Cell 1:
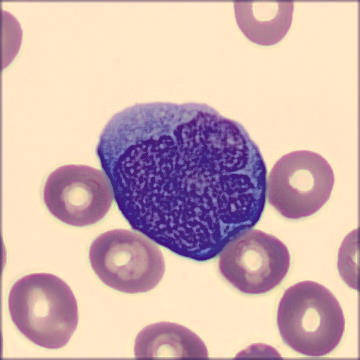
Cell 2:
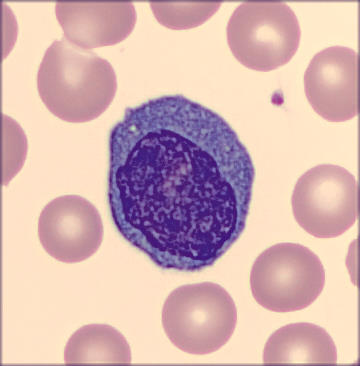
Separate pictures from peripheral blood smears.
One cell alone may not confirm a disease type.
Cell 1: acute promyelocytic leukemia (AML-M3) cell
Cell 2: hyperbasophilic/activated lymphocyte